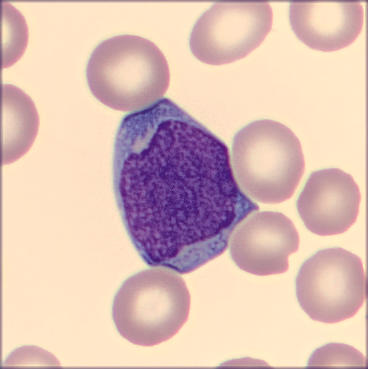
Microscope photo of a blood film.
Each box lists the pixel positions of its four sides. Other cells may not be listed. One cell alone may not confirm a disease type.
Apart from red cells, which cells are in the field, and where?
Myeloblast: left=109, top=96, right=246, bottom=275